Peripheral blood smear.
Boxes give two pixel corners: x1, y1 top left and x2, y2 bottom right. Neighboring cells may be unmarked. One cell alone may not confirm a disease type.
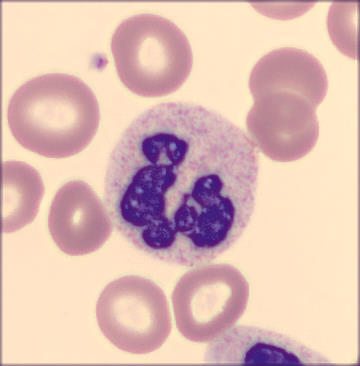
Neutrophil: x1=102 y1=100 x2=259 y2=268